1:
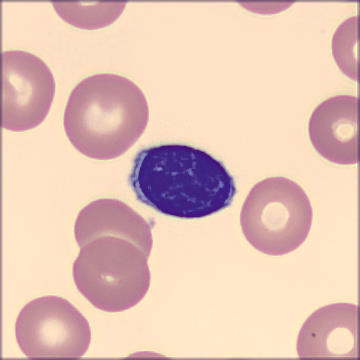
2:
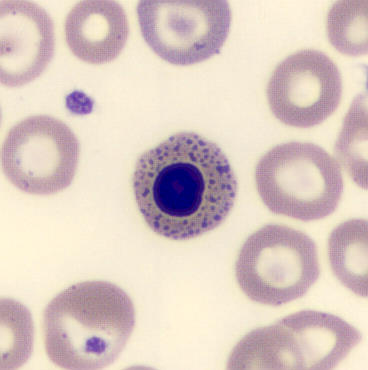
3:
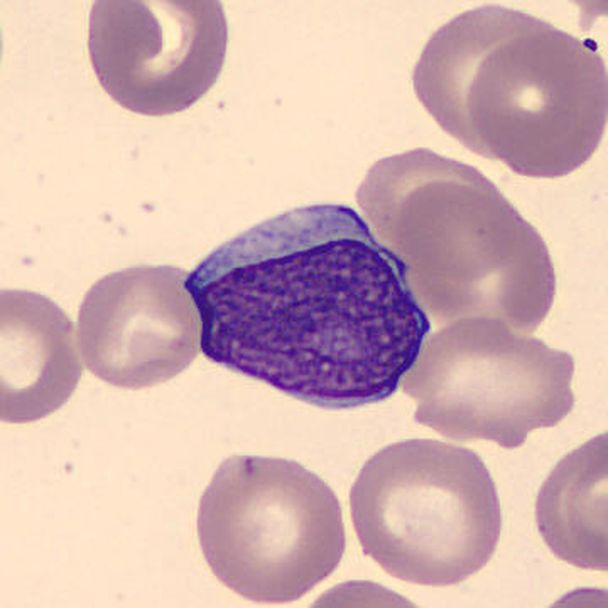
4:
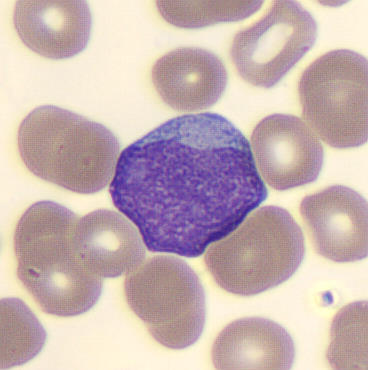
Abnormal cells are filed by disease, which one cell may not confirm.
Separate pictures from peripheral blood smears.
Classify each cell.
1: chronic lymphocytic leukemia cell
2: erythroblast
3: myeloblast
4: myeloblast